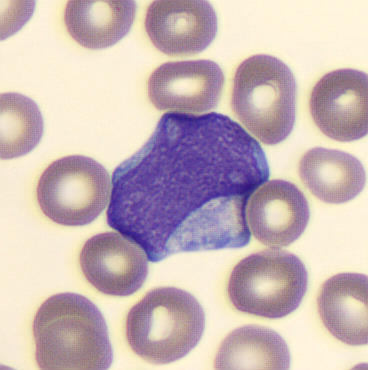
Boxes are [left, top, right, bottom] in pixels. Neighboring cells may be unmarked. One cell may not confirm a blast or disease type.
Blood smear, cell morphology.
[102, 107, 273, 265]: myeloblast